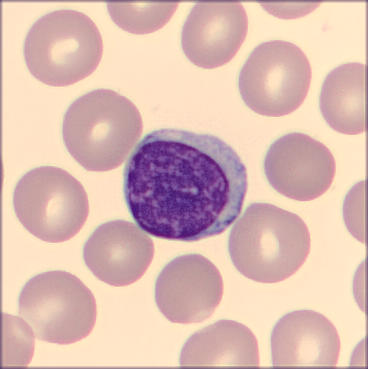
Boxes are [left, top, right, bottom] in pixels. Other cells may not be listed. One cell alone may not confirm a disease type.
Microscope photo of a blood film.
Chronic lymphocytic leukemia cell: [122, 125, 248, 242]